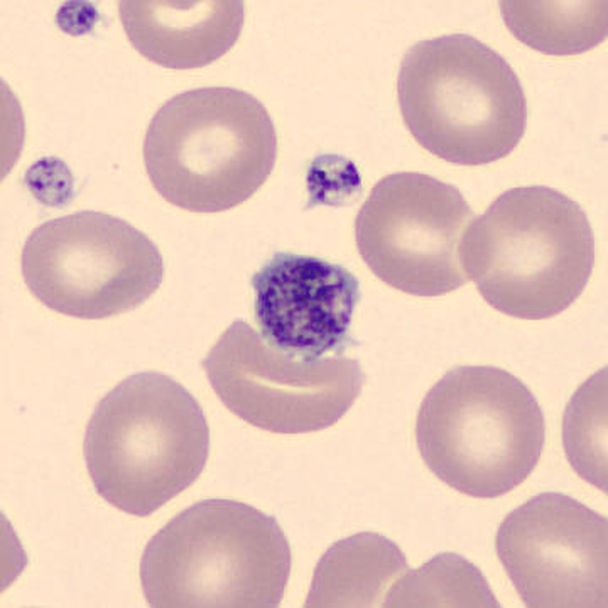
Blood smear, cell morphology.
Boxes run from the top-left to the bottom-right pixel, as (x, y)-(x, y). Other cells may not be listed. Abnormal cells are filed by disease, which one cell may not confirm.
Giant platelet: (244, 257)-(364, 357)